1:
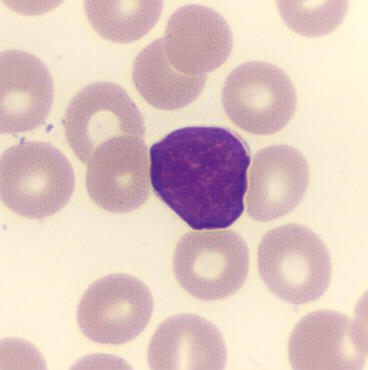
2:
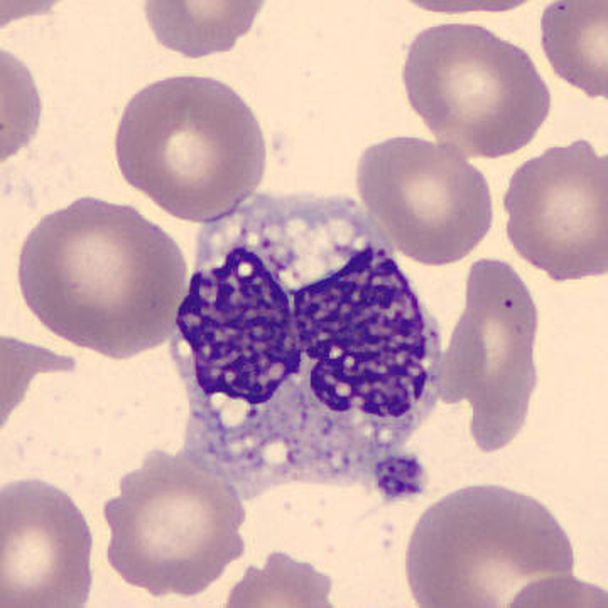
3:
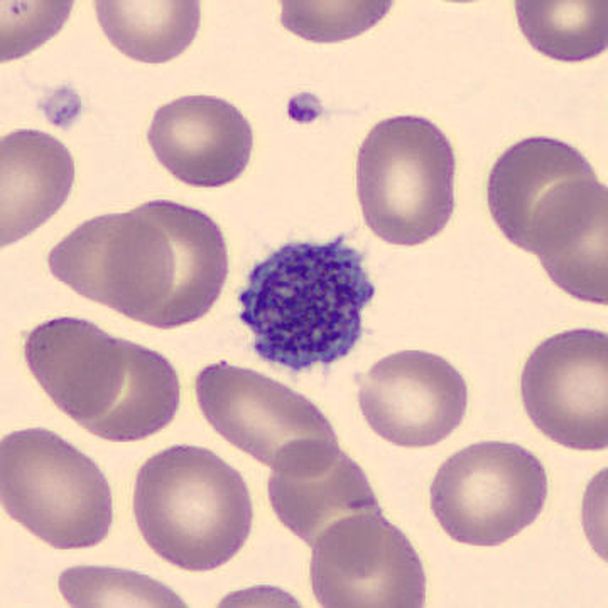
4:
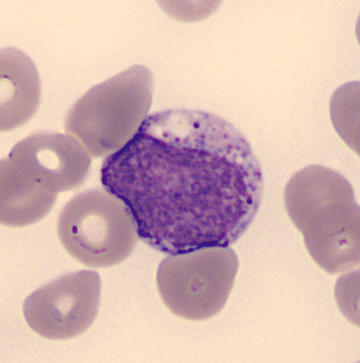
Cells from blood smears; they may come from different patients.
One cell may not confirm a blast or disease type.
1: follicular lymphoma cell
2: monocyte
3: giant platelet
4: myelocyte